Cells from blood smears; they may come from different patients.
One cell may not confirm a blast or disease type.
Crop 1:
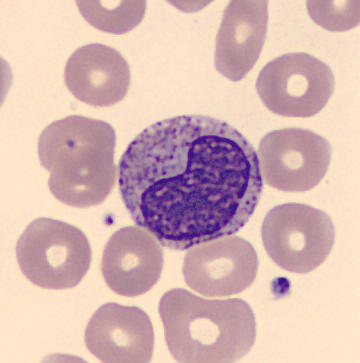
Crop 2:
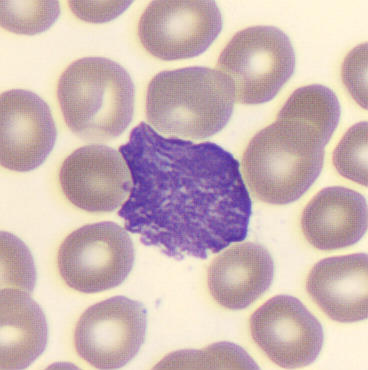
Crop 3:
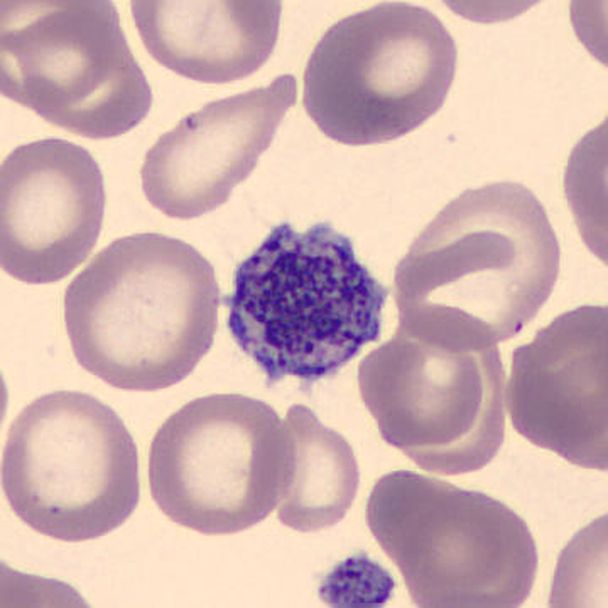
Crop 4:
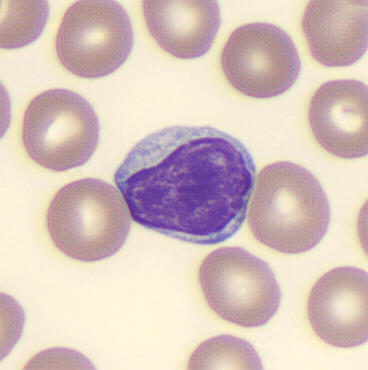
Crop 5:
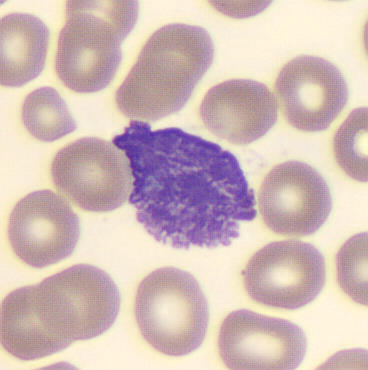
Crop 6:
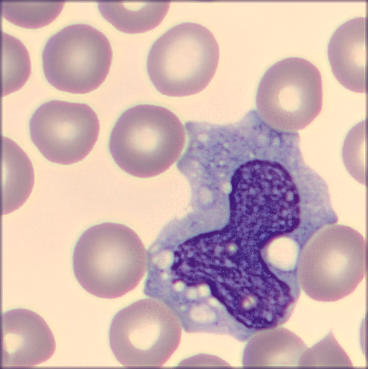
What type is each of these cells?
Crop 1: metamyelocyte
Crop 2: lysed cell
Crop 3: giant platelet
Crop 4: chronic lymphocytic leukemia cell
Crop 5: lysed cell
Crop 6: monocyte